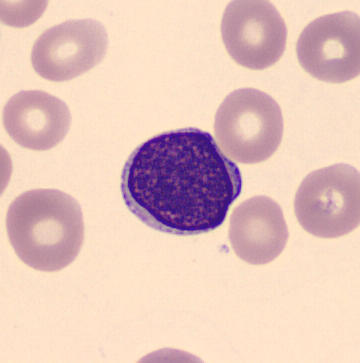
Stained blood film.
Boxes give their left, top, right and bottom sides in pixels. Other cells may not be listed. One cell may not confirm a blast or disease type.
Lymphocyte: left=121, top=126, right=240, bottom=237